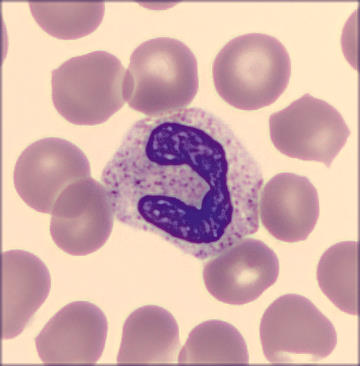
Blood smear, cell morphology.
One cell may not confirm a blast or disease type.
Neutrophil.